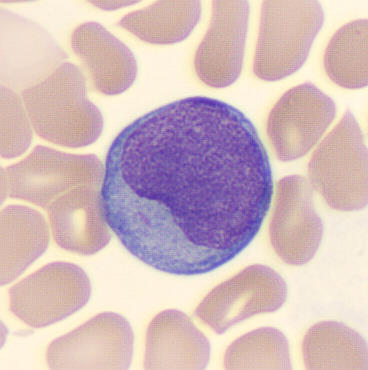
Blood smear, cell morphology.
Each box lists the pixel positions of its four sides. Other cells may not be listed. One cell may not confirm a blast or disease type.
left=96, top=94, right=277, bottom=279: myeloblast